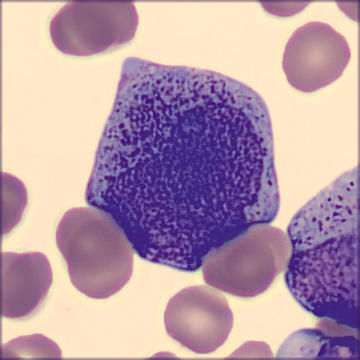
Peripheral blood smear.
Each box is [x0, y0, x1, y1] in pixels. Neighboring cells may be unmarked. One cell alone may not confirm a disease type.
Acute promyelocytic leukemia (AML-M3) cell: [85, 59, 276, 272]